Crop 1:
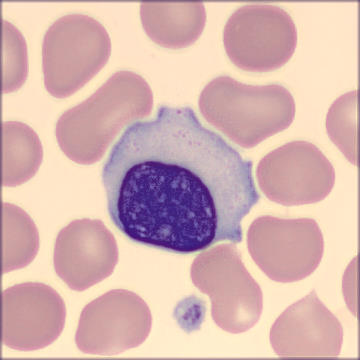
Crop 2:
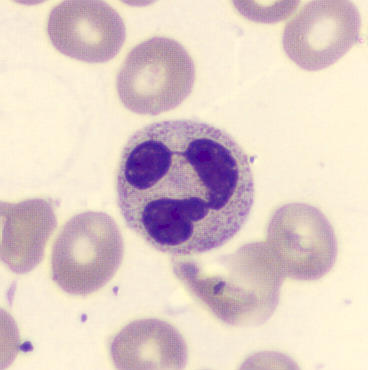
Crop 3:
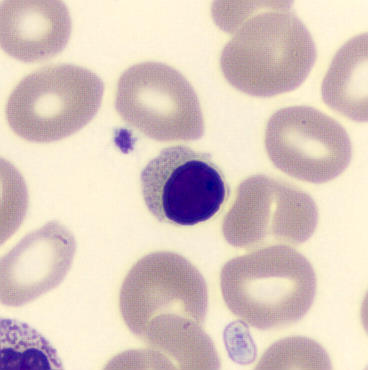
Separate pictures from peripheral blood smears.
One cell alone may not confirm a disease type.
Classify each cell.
Crop 1: large granular lymphocyte
Crop 2: neutrophil
Crop 3: erythroblast